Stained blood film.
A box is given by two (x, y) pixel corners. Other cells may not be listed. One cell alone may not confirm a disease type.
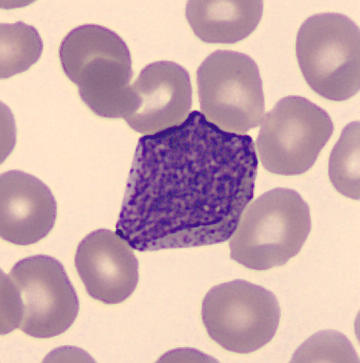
Myelocyte: (113, 109)-(259, 252)